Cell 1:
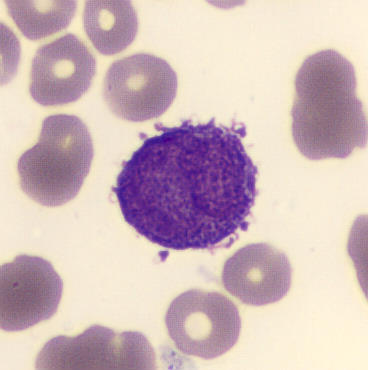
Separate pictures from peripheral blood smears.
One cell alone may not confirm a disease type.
Acute promyelocytic leukemia (AML-M3) cell.
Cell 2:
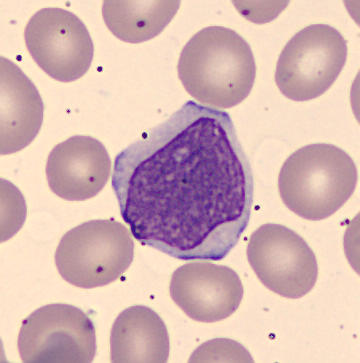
Mantle cell lymphoma cell.
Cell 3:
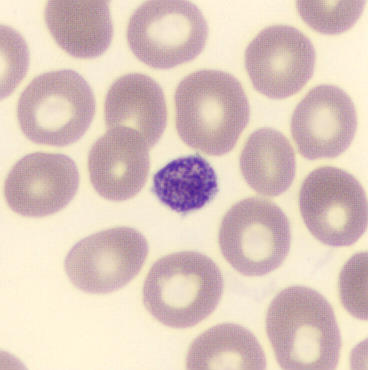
Giant platelet.
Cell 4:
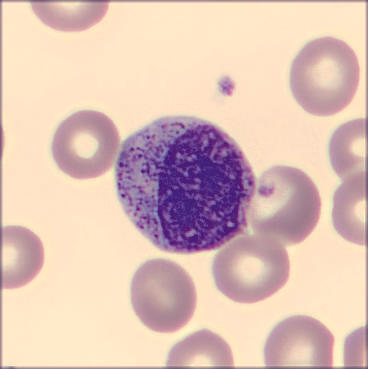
Myelocyte.